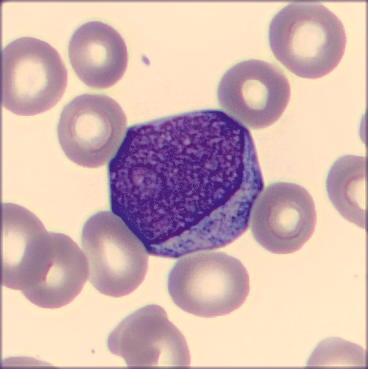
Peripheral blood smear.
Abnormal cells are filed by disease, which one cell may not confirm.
Classified as a myeloblast.